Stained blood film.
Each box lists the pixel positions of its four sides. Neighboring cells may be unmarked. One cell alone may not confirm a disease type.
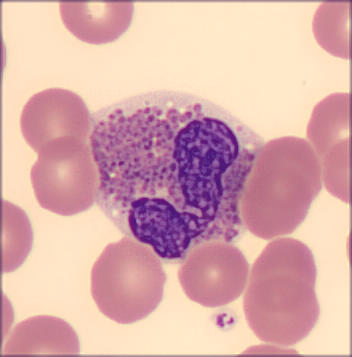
Eosinophil: left=87, top=86, right=260, bottom=263